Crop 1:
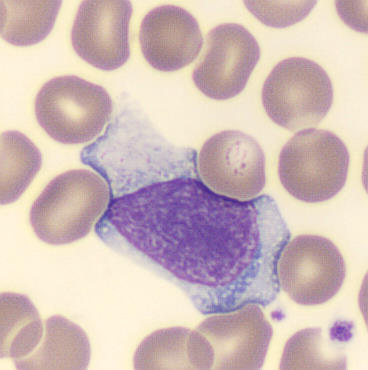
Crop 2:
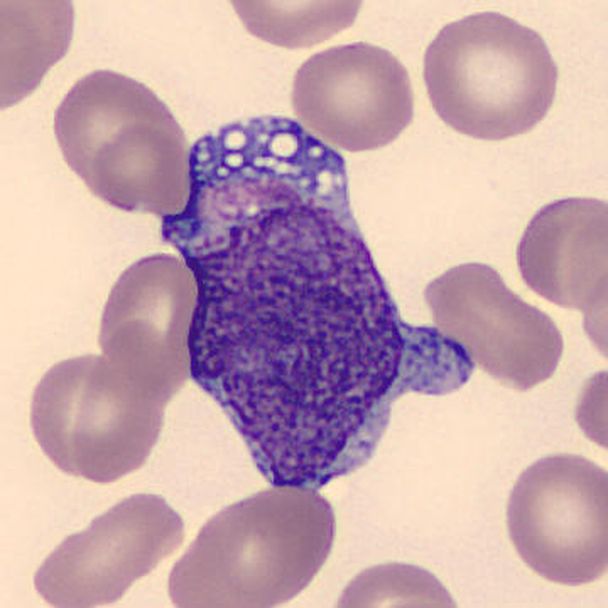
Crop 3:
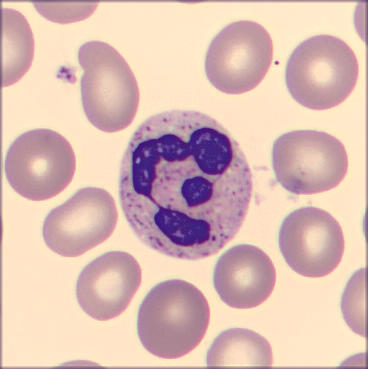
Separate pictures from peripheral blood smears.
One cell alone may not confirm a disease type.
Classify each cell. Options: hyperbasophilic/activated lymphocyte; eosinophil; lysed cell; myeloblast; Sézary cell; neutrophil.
Crop 1: hyperbasophilic/activated lymphocyte
Crop 2: myeloblast
Crop 3: neutrophil